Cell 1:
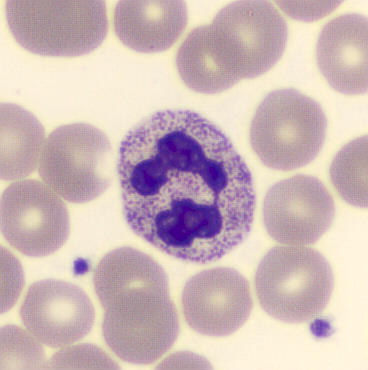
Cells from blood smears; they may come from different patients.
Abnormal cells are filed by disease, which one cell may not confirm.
Neutrophil.
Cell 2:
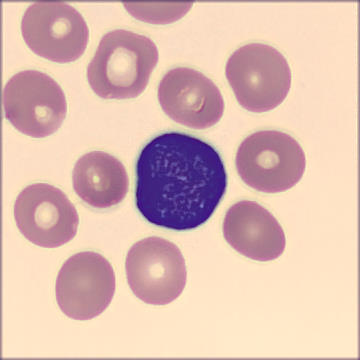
Lymphoblast.